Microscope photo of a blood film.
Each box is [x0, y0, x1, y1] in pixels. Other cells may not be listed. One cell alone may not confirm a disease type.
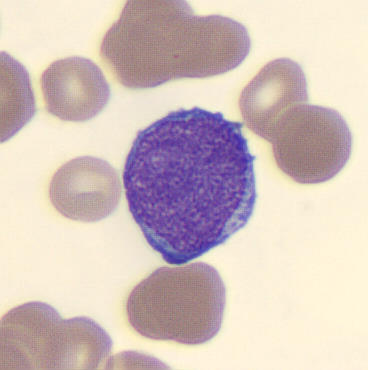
Undifferentiated blast: [118, 102, 261, 270]